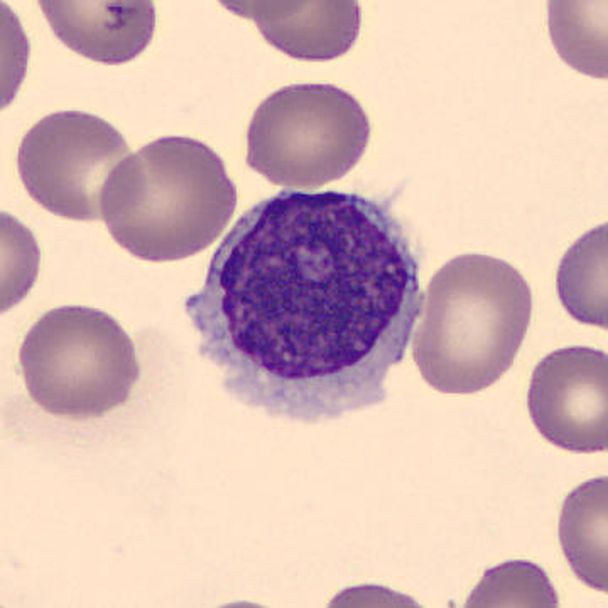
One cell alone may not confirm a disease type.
Stained blood film.
The cell is a marginal zone lymphoma cell.